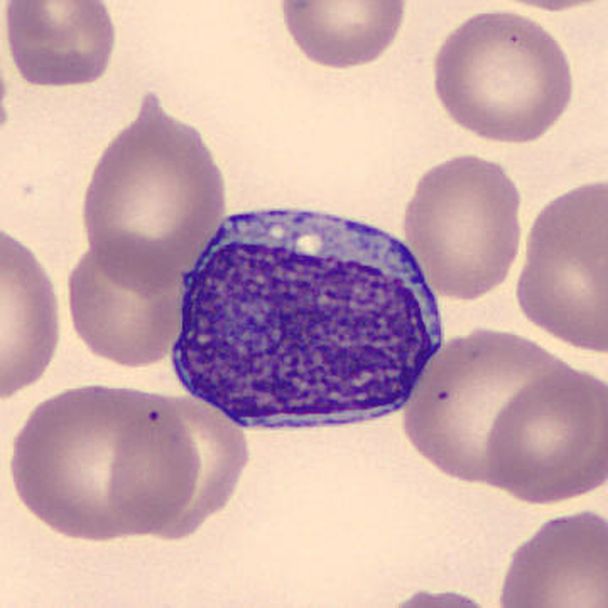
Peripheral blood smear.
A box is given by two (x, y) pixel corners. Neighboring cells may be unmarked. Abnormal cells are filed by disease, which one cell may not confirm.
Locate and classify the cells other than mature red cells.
Myeloblast: (169, 203)-(443, 430)